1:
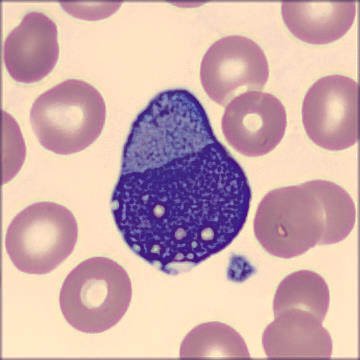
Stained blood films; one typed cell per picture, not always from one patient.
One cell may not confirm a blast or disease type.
Myeloblast.
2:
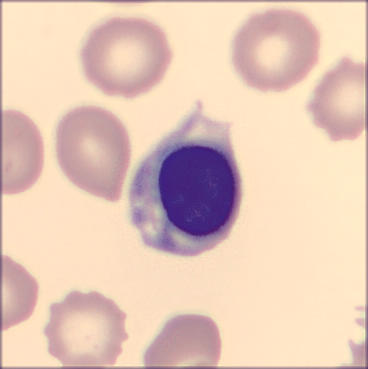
Erythroblast.
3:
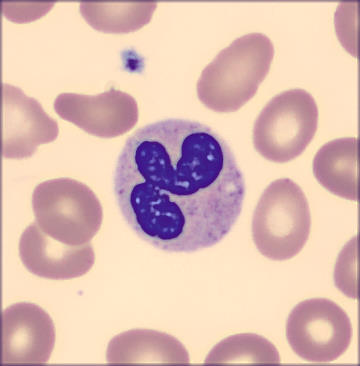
Neutrophil.
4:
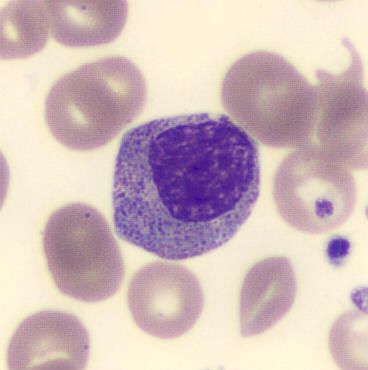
Myelocyte.